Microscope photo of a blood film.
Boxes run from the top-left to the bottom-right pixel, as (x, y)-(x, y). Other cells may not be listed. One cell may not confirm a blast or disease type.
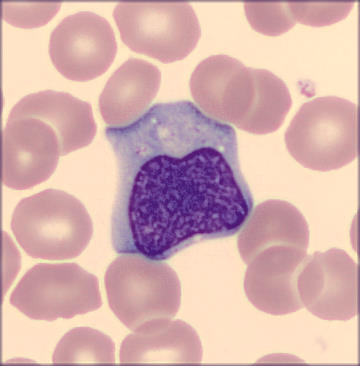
(106, 99)-(252, 260): hyperbasophilic/activated lymphocyte